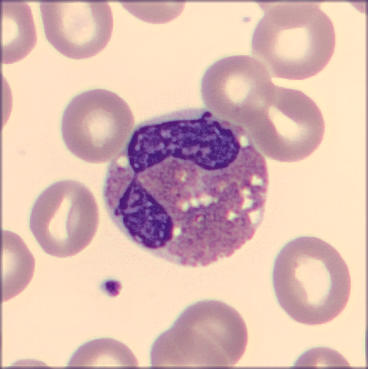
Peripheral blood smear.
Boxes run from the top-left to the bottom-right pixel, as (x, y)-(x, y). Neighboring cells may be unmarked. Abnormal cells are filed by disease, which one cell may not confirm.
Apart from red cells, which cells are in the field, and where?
Eosinophil: (101, 107)-(269, 268)